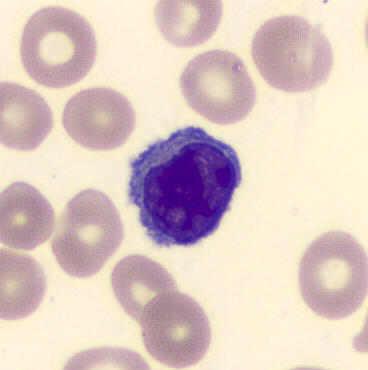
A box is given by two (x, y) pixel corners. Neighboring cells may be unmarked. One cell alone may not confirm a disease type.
Stained blood film.
Lymphocyte: (126, 124)-(243, 249)